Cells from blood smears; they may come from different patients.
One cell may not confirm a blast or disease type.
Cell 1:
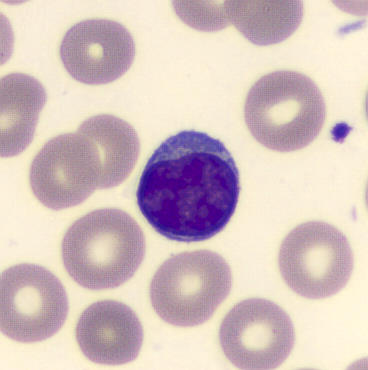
Lymphocyte.
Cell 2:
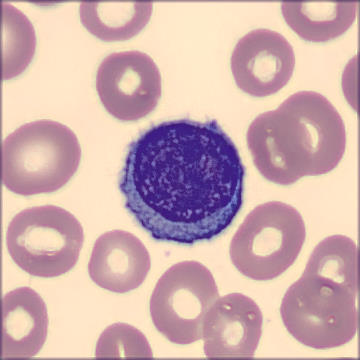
Mantle cell lymphoma cell.
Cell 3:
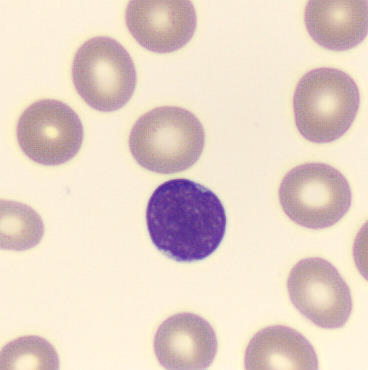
Follicular lymphoma cell.
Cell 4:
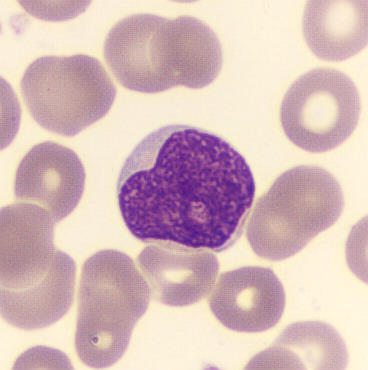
Myeloblast.
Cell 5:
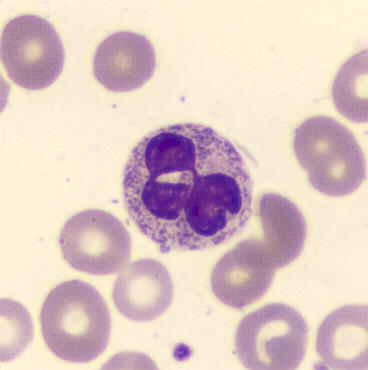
Neutrophil.
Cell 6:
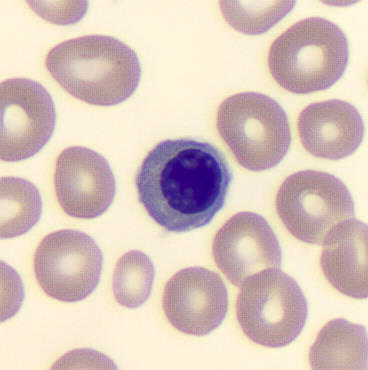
Erythroblast.